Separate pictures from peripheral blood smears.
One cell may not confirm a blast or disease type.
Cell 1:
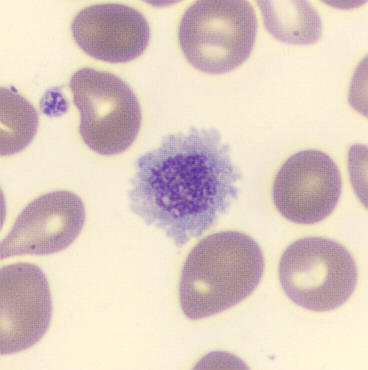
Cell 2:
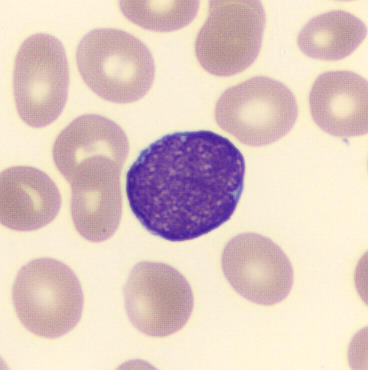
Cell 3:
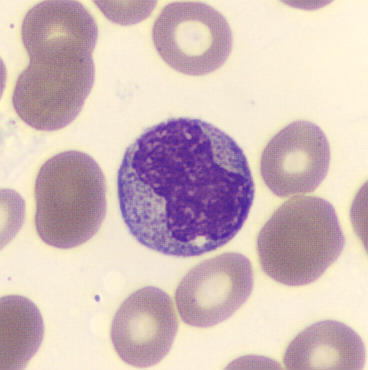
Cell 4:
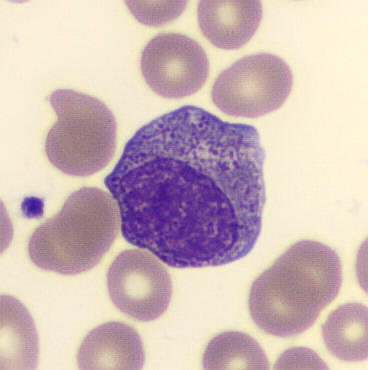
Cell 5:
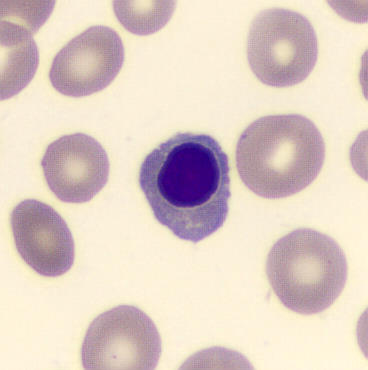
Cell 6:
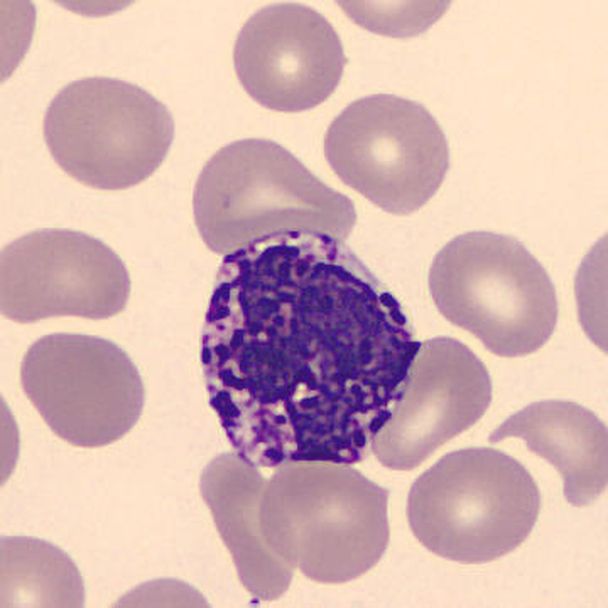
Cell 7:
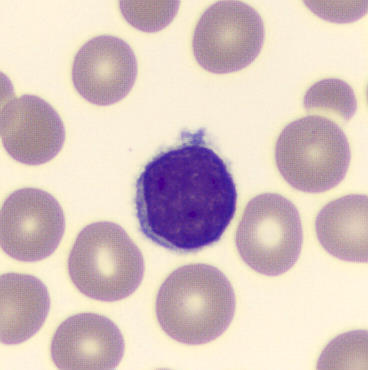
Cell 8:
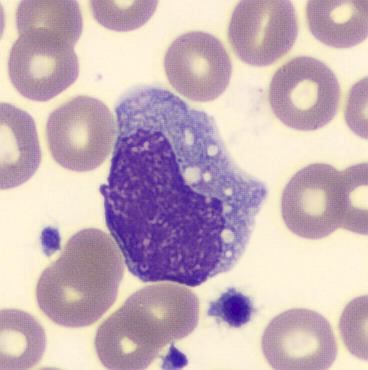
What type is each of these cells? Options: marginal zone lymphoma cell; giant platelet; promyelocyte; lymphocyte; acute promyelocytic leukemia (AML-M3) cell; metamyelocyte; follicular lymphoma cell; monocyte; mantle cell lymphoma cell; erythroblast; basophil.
Cell 1: giant platelet
Cell 2: mantle cell lymphoma cell
Cell 3: metamyelocyte
Cell 4: promyelocyte
Cell 5: erythroblast
Cell 6: basophil
Cell 7: lymphocyte
Cell 8: monocyte